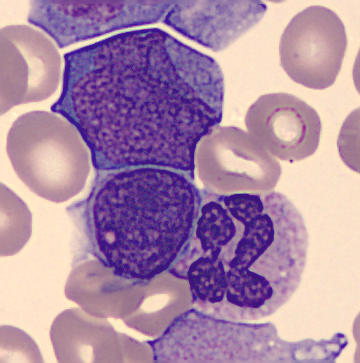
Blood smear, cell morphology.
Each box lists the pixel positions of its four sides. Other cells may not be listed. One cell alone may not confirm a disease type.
3 cells are marked: myeloblast (1), undifferentiated blast (1) and neutrophil (1).
Myeloblast: left=46, top=12, right=228, bottom=176
Undifferentiated blast: left=74, top=177, right=176, bottom=274
Neutrophil: left=186, top=187, right=297, bottom=296